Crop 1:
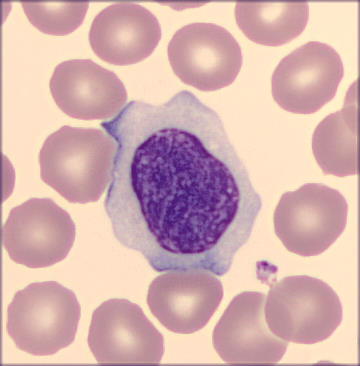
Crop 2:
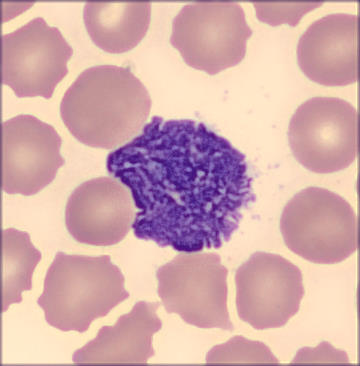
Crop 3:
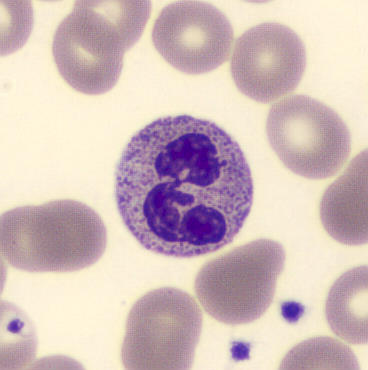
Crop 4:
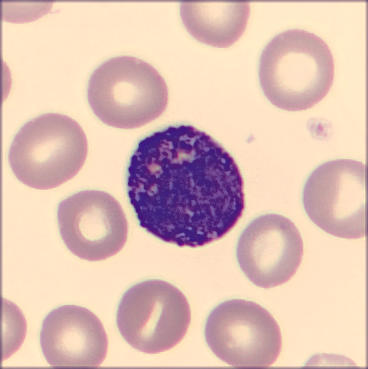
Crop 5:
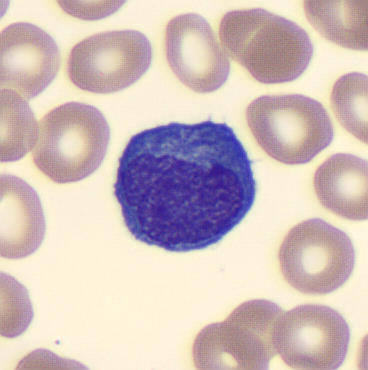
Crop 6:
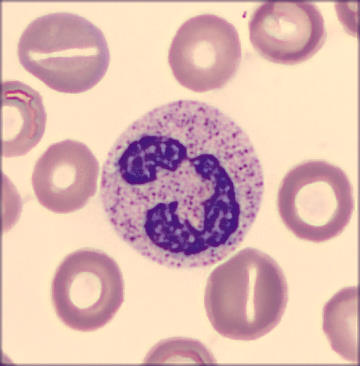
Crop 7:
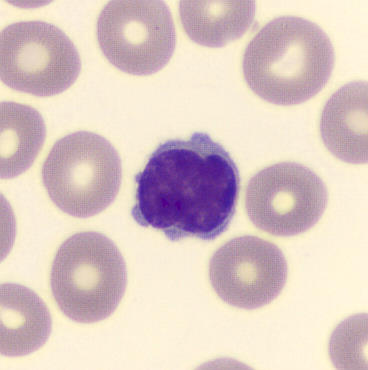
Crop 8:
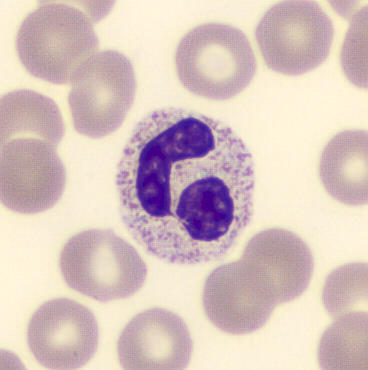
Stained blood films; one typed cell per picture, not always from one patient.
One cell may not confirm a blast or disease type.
Crop 1: hyperbasophilic/activated lymphocyte
Crop 2: lysed cell
Crop 3: neutrophil
Crop 4: basophil
Crop 5: hyperbasophilic/activated lymphocyte
Crop 6: neutrophil
Crop 7: Sézary cell
Crop 8: neutrophil